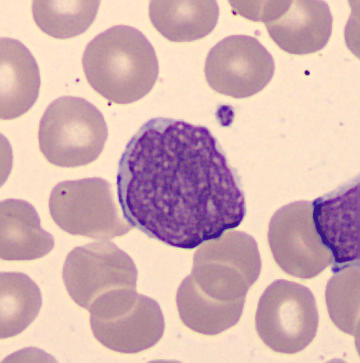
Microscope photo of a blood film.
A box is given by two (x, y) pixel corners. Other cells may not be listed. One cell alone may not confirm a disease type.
(113, 116)-(246, 250): mantle cell lymphoma cell